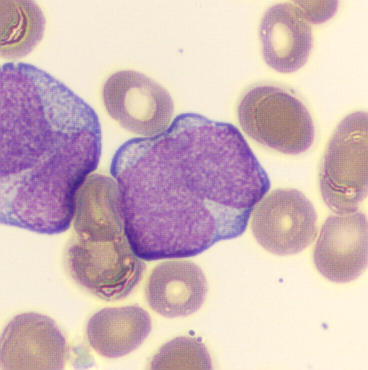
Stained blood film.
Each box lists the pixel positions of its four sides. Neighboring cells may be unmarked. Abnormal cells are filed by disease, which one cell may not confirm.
left=0, top=31, right=110, bottom=245: lysed cell
left=106, top=109, right=273, bottom=263: acute promyelocytic leukemia (AML-M3) cell